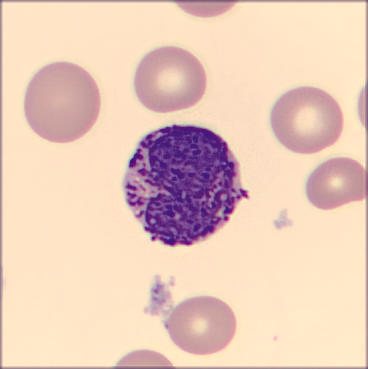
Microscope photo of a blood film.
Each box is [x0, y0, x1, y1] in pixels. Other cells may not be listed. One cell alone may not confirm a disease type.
Basophil: [121, 121, 243, 248]